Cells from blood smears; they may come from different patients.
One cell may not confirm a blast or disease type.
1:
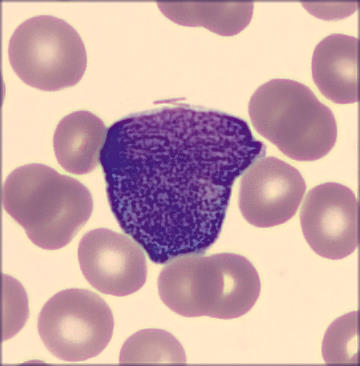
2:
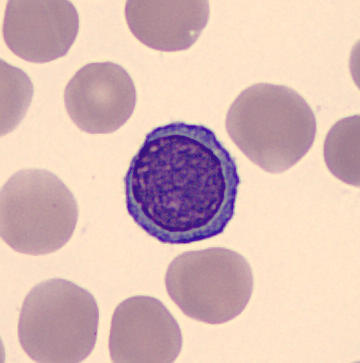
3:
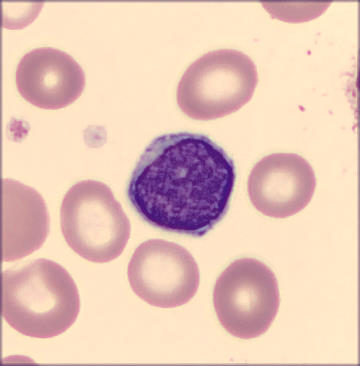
1: acute promyelocytic leukemia (AML-M3) cell
2: chronic lymphocytic leukemia cell
3: chronic lymphocytic leukemia cell